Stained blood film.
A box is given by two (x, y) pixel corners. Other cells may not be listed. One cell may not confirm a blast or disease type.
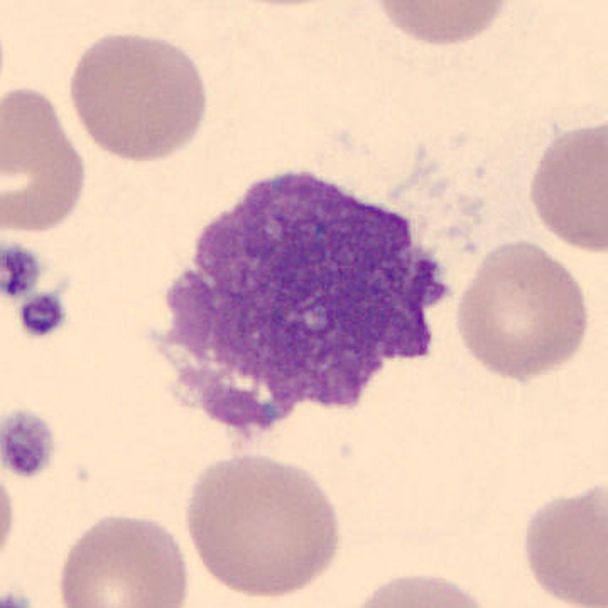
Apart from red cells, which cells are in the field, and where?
Lysed cell: (156, 166)-(441, 430)